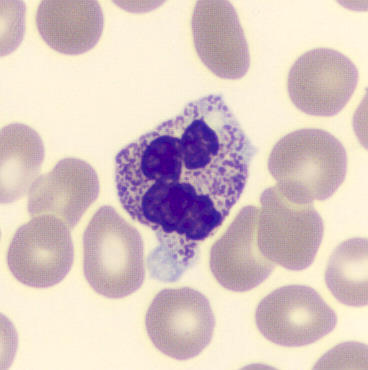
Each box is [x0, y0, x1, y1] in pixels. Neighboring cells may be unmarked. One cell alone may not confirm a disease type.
Microscope photo of a blood film.
[114, 91, 254, 285]: neutrophil